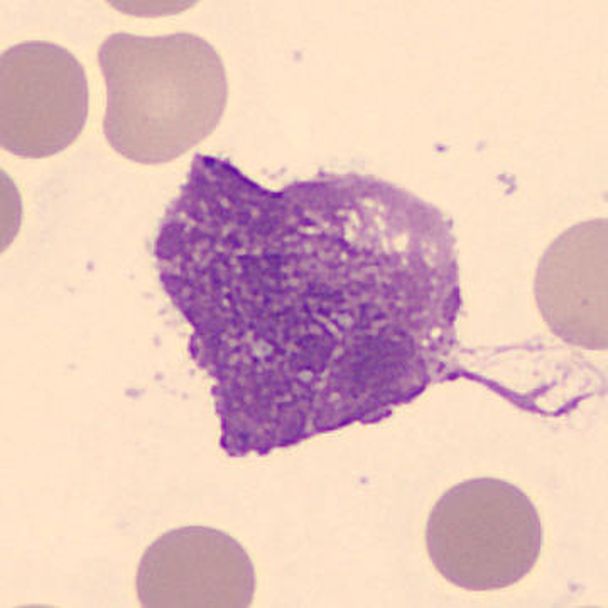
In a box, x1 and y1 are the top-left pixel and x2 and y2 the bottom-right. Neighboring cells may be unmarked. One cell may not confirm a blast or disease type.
Stained blood film.
x1=151 y1=138 x2=468 y2=461: lysed cell